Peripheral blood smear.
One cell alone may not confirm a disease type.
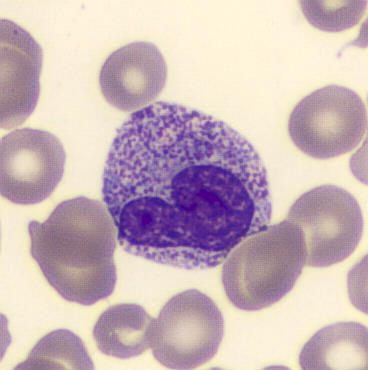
Classified as a neutrophil.